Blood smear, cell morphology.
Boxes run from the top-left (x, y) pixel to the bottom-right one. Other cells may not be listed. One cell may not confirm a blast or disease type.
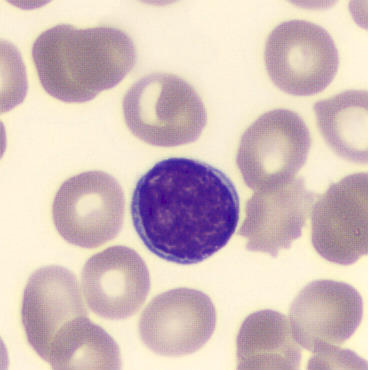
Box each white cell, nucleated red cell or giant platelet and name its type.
Marginal zone lymphoma cell: (127, 153) to (242, 266)